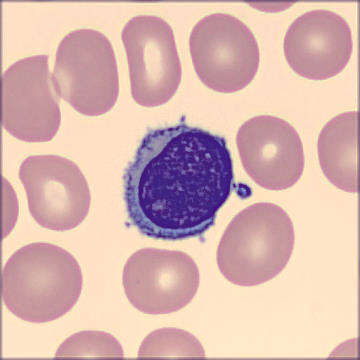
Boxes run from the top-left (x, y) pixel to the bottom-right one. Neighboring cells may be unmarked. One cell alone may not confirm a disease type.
Blood smear, cell morphology.
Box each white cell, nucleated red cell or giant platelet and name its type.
Large granular lymphocyte: (122, 121) to (234, 242)